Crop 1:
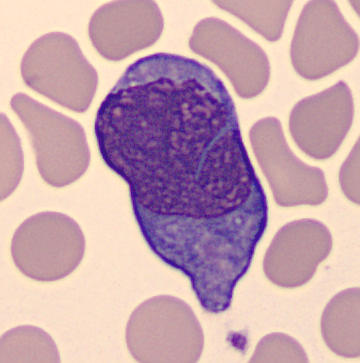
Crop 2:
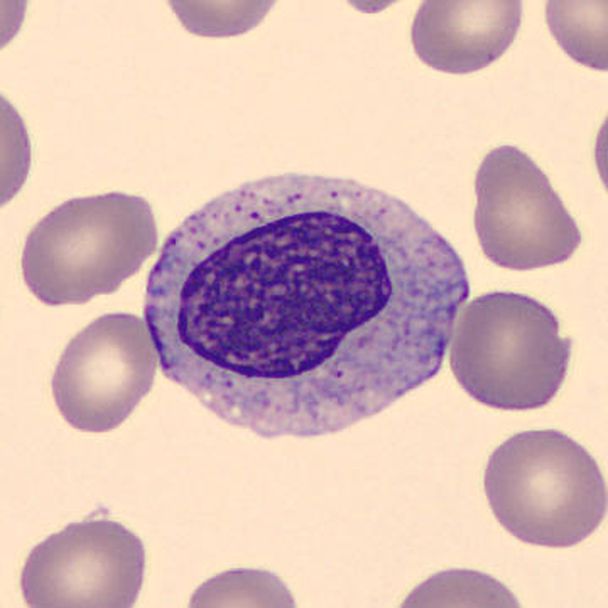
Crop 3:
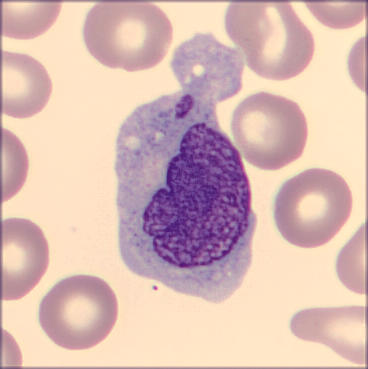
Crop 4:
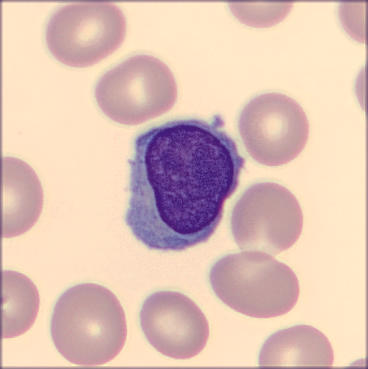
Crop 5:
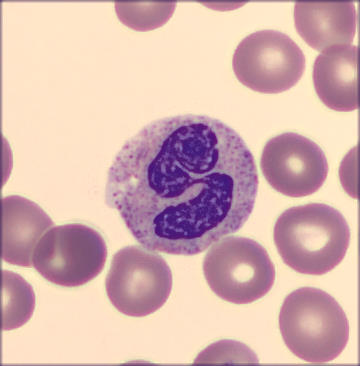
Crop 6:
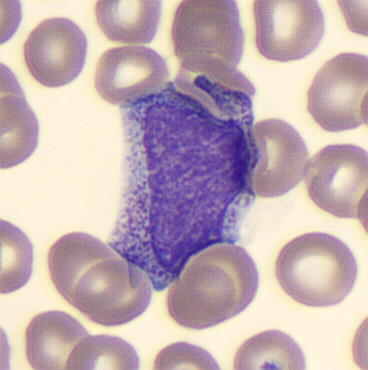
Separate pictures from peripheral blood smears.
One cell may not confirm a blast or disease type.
Crop 1: hyperbasophilic/activated lymphocyte
Crop 2: myelocyte
Crop 3: monocyte
Crop 4: lymphocyte
Crop 5: neutrophil
Crop 6: myeloblast